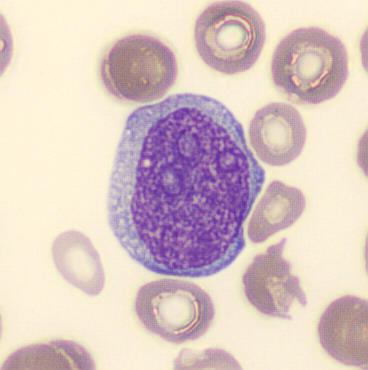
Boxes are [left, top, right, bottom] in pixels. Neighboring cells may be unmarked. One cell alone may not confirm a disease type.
Stained blood film.
Undifferentiated blast: [100, 89, 263, 283]